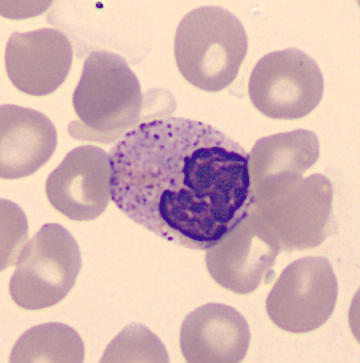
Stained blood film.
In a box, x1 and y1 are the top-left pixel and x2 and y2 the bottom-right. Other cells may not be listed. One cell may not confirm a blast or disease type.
x1=106 y1=115 x2=252 y2=253: metamyelocyte